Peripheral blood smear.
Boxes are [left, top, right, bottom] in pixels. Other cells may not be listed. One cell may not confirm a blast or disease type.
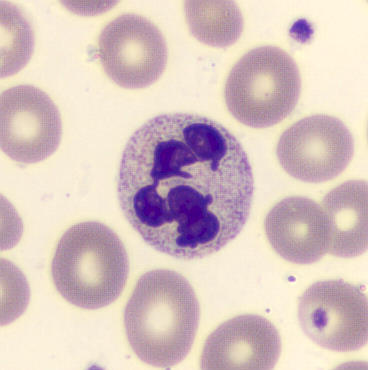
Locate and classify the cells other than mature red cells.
Neutrophil: [115, 108, 256, 260]